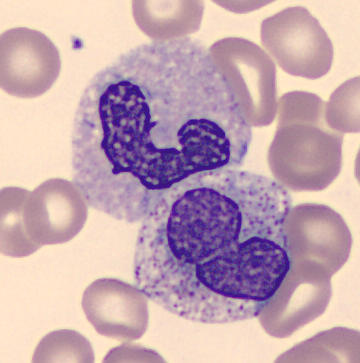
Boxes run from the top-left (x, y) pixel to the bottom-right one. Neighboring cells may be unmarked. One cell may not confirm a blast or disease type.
Blood smear, cell morphology.
(130, 167) to (294, 325): metamyelocyte